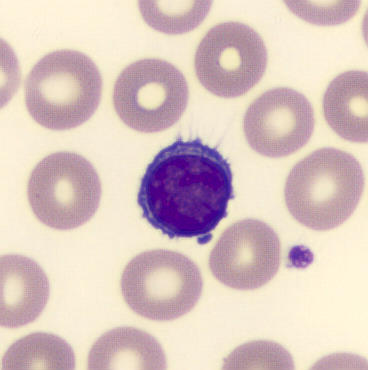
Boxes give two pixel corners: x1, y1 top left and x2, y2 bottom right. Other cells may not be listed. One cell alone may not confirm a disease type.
Stained blood film.
Lymphocyte: x1=135 y1=136 x2=236 y2=241